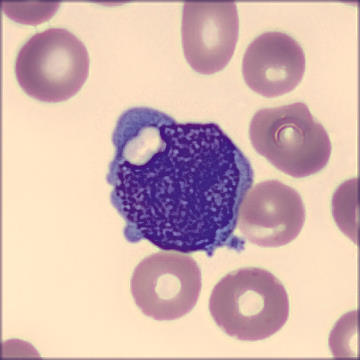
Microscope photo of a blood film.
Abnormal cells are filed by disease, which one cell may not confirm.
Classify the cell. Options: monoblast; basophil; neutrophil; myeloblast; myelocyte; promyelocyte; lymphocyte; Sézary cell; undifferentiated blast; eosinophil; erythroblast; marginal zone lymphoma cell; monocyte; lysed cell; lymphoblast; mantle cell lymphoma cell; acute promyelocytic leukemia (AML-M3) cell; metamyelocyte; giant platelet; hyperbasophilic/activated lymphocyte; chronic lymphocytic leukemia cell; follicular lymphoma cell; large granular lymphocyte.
This is an undifferentiated blast.